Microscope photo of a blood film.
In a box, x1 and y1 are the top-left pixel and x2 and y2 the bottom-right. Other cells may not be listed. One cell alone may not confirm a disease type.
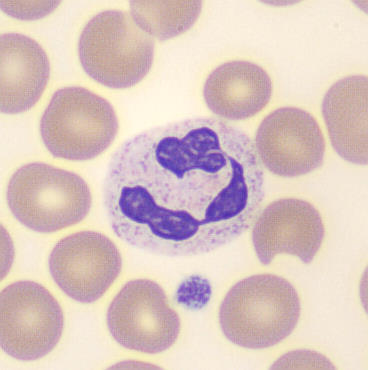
Neutrophil: x1=101 y1=115 x2=263 y2=260